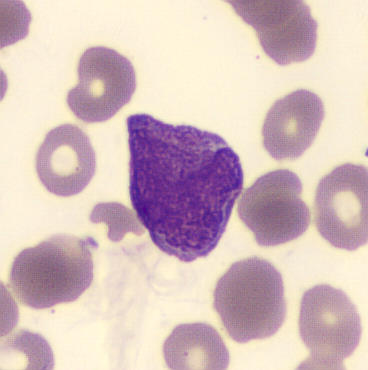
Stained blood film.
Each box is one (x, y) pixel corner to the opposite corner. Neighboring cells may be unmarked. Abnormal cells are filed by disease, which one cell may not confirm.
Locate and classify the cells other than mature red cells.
Acute promyelocytic leukemia (AML-M3) cell: (126, 113) to (244, 262)